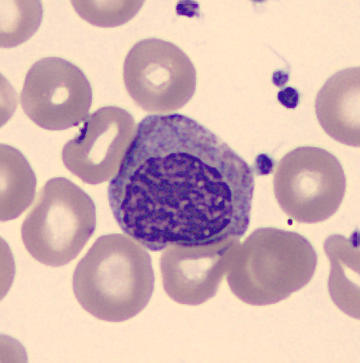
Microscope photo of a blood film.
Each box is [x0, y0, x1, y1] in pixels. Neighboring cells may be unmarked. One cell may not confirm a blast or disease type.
Myelocyte: [106, 112, 254, 259]